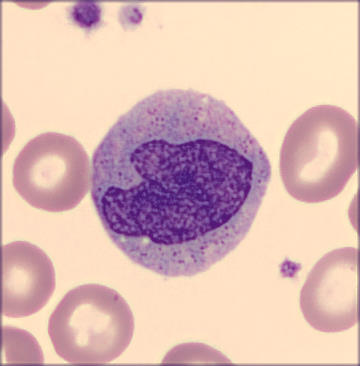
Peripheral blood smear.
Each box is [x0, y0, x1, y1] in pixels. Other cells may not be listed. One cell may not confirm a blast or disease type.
Monocyte: [88, 86, 266, 282]